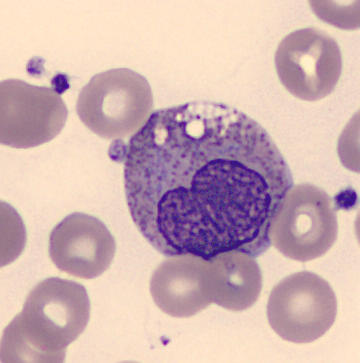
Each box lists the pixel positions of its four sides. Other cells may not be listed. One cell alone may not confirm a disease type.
Stained blood film.
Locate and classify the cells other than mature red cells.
Myelocyte: left=122, top=96, right=292, bottom=263